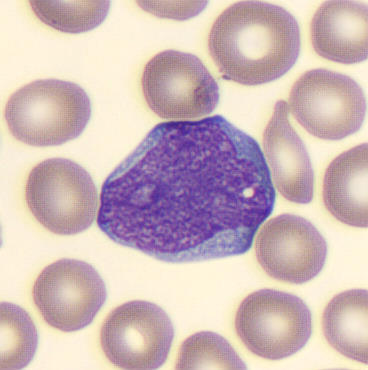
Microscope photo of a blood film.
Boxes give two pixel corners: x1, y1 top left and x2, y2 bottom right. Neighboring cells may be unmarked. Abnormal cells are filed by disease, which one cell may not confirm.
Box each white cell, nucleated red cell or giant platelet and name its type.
Myeloblast: x1=93 y1=108 x2=278 y2=267